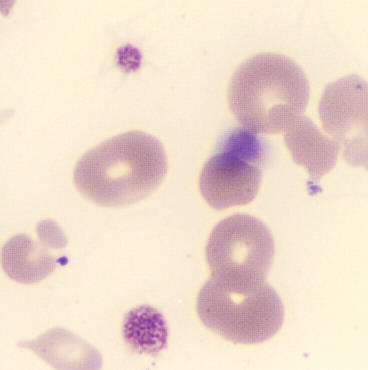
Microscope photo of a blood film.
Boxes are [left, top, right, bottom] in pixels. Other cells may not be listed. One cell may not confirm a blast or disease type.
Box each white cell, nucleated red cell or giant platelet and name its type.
Giant platelet: [112, 279, 183, 362]